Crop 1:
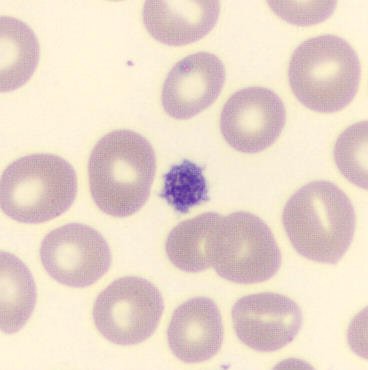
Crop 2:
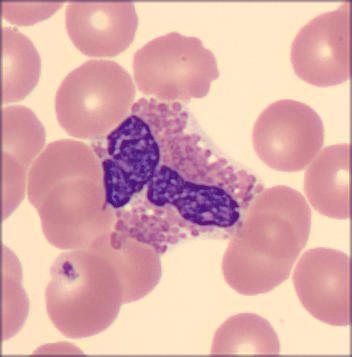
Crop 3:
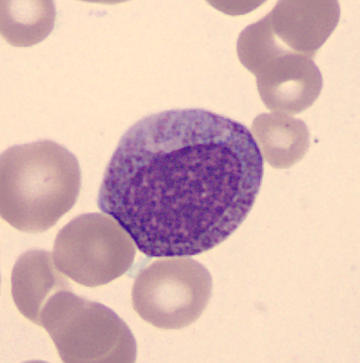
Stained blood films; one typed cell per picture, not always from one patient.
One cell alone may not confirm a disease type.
Crop 1: giant platelet
Crop 2: eosinophil
Crop 3: myelocyte